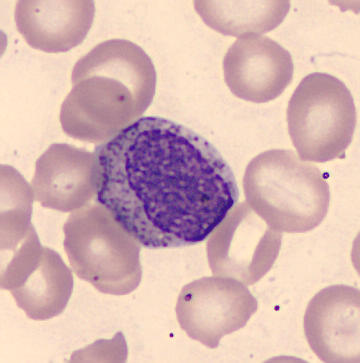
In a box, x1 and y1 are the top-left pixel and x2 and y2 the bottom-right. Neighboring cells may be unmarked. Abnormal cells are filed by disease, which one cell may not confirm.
Microscope photo of a blood film.
x1=90 y1=113 x2=238 y2=250: myelocyte